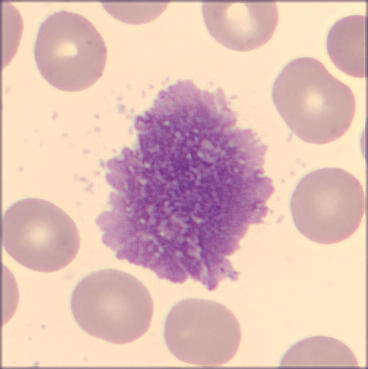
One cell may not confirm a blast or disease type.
Peripheral blood smear.
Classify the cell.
Lysed cell.